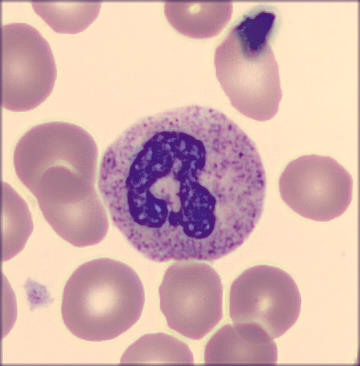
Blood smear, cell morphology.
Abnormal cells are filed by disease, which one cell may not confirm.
Cell type: neutrophil.